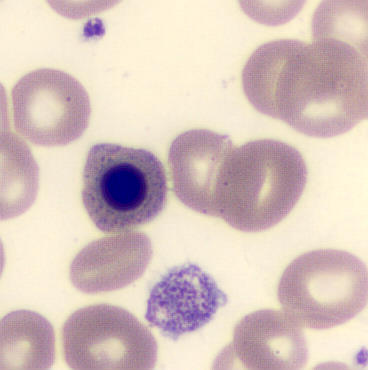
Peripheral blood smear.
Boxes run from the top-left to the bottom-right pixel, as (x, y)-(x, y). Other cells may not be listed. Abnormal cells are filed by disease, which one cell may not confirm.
(63, 123)-(194, 229): erythroblast
(135, 250)-(224, 345): giant platelet